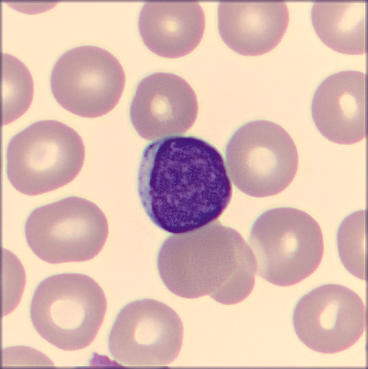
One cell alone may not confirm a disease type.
Stained blood film.
Cell type: chronic lymphocytic leukemia cell.